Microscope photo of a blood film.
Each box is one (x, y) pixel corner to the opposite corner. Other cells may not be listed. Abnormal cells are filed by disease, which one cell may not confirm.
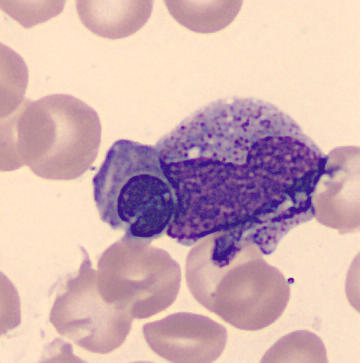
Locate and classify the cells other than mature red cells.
Metamyelocyte: (148, 98) to (360, 260)